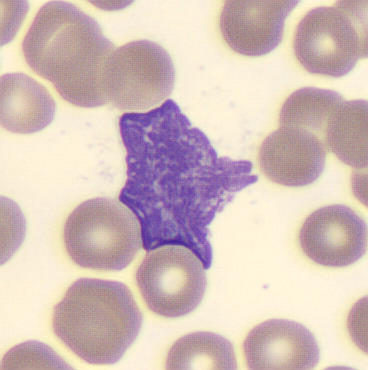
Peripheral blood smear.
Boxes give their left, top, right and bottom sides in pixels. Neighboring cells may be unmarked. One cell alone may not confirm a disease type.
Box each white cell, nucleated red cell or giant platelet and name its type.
Lysed cell: left=114, top=96, right=256, bottom=269